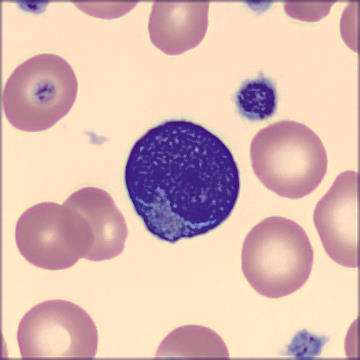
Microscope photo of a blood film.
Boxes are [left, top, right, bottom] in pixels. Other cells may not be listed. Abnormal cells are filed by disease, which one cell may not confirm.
[6, 2, 58, 14]: myeloblast
[123, 116, 242, 243]: myeloblast